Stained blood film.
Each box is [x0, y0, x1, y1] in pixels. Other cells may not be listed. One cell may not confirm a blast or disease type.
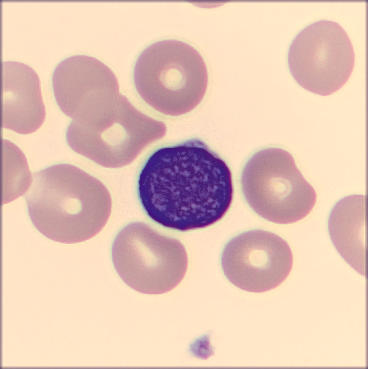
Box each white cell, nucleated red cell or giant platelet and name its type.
Lymphoblast: [136, 136, 233, 231]